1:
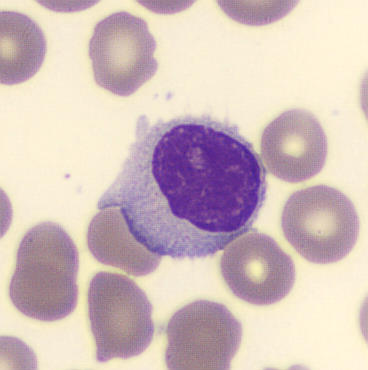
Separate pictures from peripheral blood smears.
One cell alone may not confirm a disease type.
Hyperbasophilic/activated lymphocyte.
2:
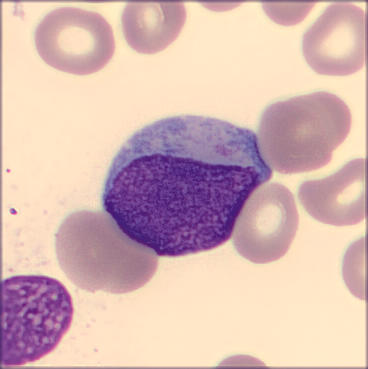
Myeloblast.
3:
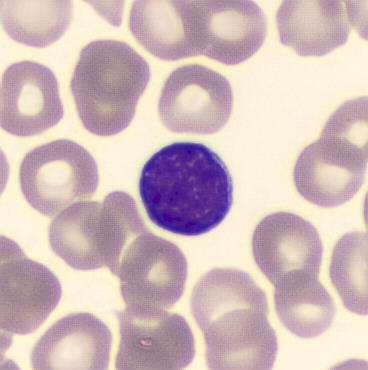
Marginal zone lymphoma cell.